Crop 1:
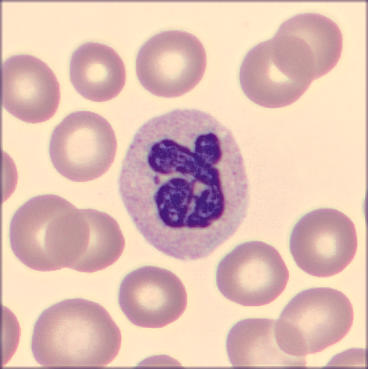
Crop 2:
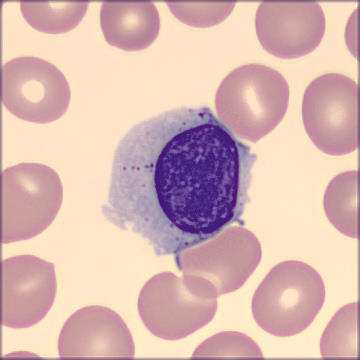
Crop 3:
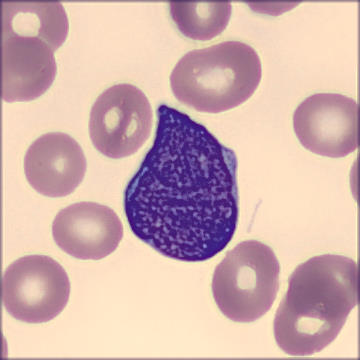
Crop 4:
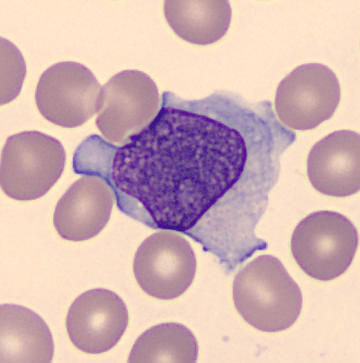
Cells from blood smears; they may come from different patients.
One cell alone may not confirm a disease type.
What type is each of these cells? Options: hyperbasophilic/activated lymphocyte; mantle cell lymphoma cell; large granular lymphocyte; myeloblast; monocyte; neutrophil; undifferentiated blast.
Crop 1: neutrophil
Crop 2: large granular lymphocyte
Crop 3: undifferentiated blast
Crop 4: hyperbasophilic/activated lymphocyte